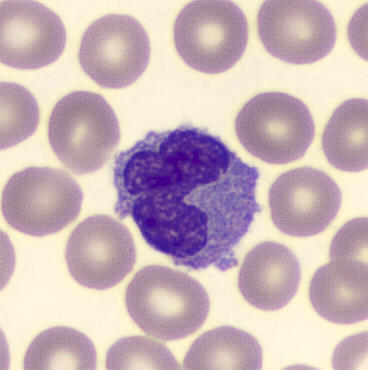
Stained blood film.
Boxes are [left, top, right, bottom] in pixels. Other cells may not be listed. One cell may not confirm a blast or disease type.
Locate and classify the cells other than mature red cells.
Monocyte: [109, 120, 262, 273]